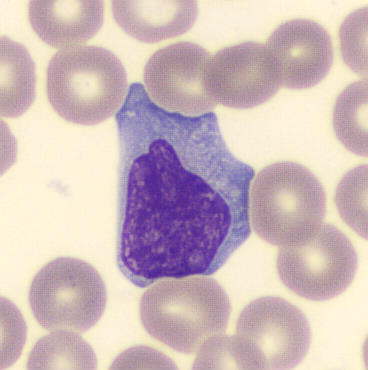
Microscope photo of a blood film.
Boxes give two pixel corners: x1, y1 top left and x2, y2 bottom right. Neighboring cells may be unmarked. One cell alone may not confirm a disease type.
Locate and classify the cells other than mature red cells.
Hyperbasophilic/activated lymphocyte: x1=110 y1=82 x2=254 y2=287